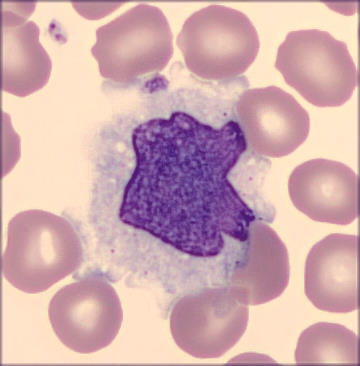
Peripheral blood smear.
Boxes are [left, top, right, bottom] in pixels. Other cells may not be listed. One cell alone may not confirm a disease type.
[85, 77, 270, 305]: monocyte